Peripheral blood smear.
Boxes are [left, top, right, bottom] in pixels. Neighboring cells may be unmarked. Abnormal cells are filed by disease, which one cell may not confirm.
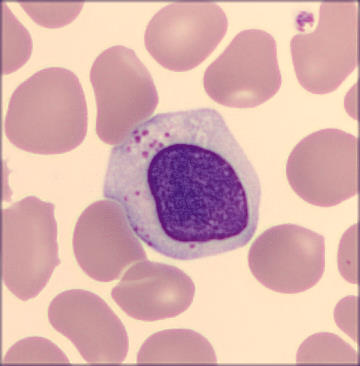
[102, 107, 262, 261]: large granular lymphocyte